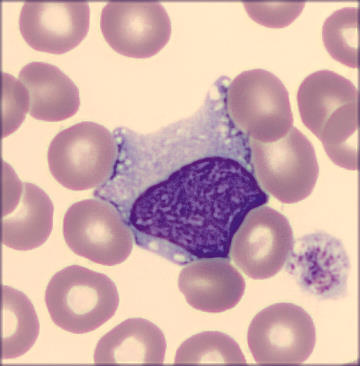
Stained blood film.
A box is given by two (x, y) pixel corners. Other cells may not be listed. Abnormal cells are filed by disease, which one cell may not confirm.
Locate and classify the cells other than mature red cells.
Hyperbasophilic/activated lymphocyte: (100, 106)-(263, 266)